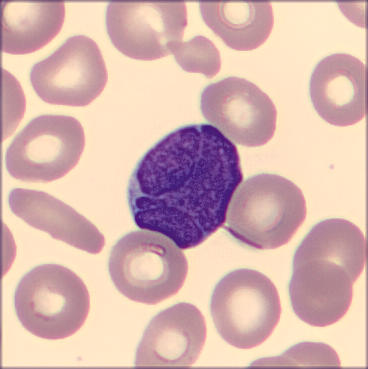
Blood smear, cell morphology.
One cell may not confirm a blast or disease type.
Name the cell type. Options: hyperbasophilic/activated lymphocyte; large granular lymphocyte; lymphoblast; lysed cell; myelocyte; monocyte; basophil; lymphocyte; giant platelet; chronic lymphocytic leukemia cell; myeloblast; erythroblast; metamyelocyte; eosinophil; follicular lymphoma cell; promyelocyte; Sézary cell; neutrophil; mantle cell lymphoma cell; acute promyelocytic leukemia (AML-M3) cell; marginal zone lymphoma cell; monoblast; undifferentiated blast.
Lymphoblast.